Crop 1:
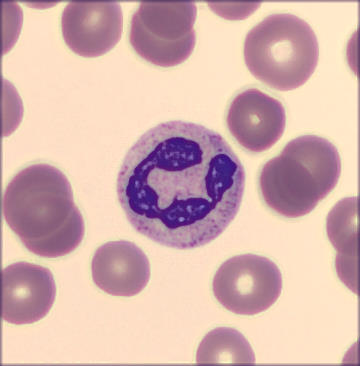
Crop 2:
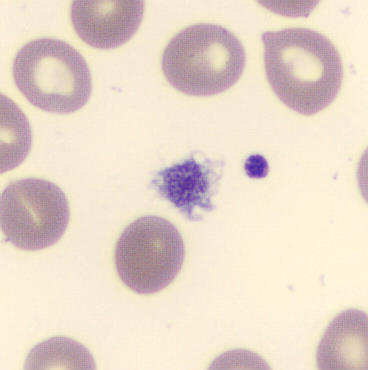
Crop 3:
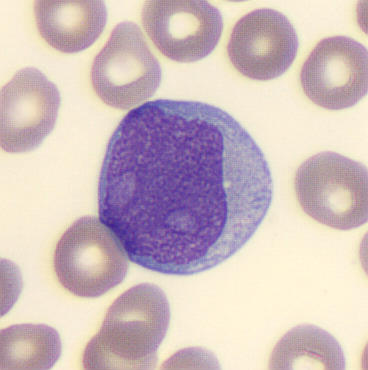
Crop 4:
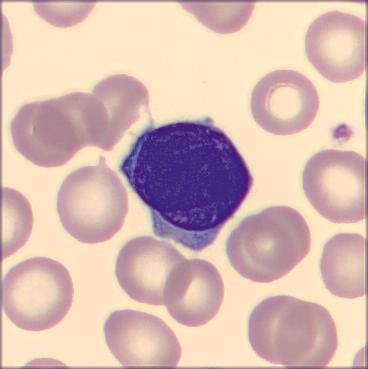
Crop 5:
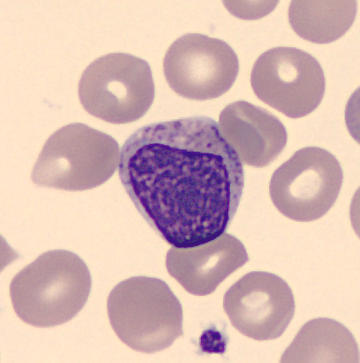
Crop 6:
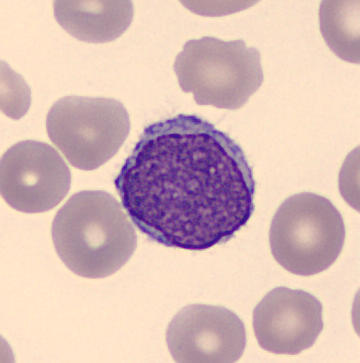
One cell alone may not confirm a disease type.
Cells from blood smears; they may come from different patients.
Crop 1: neutrophil
Crop 2: giant platelet
Crop 3: myeloblast
Crop 4: Sézary cell
Crop 5: myelocyte
Crop 6: mantle cell lymphoma cell